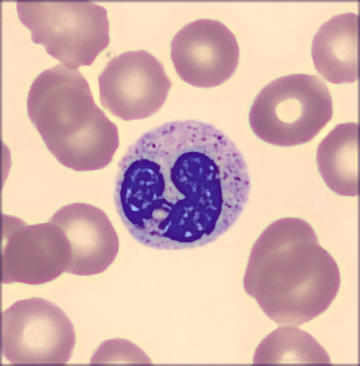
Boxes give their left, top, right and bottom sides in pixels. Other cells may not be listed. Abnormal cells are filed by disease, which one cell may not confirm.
Peripheral blood smear.
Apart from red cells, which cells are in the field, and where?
Neutrophil: left=113, top=117, right=252, bottom=254